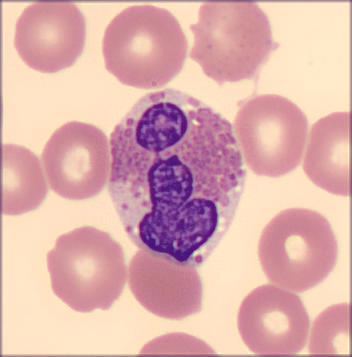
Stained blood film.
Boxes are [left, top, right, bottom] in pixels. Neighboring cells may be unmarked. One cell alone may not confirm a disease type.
Eosinophil: [107, 86, 246, 267]